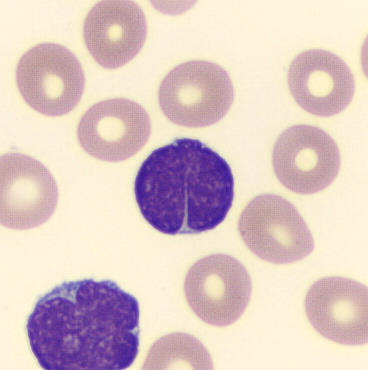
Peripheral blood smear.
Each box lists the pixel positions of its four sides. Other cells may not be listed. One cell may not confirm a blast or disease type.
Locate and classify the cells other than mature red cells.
Mantle cell lymphoma cell: left=25, top=274, right=143, bottom=369
Mantle cell lymphoma cell: left=132, top=134, right=237, bottom=238